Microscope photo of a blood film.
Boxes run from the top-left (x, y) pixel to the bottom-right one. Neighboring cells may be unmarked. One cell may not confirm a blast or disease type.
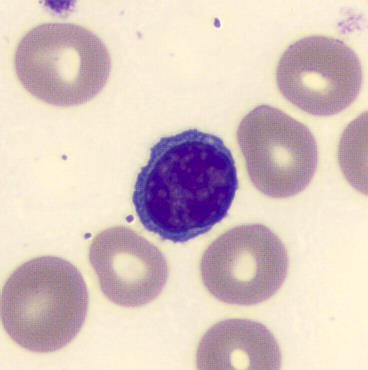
(132, 125) to (240, 243): lymphocyte